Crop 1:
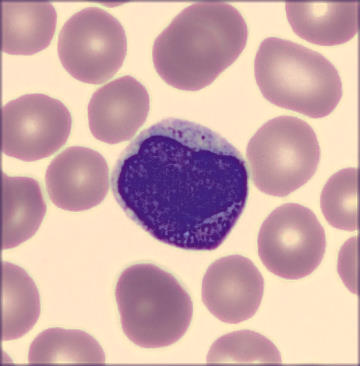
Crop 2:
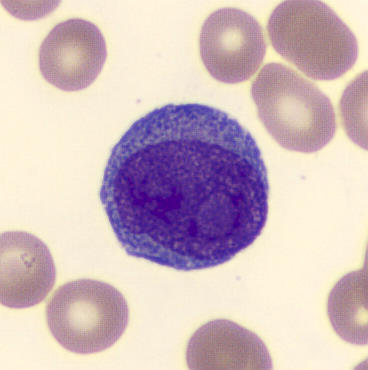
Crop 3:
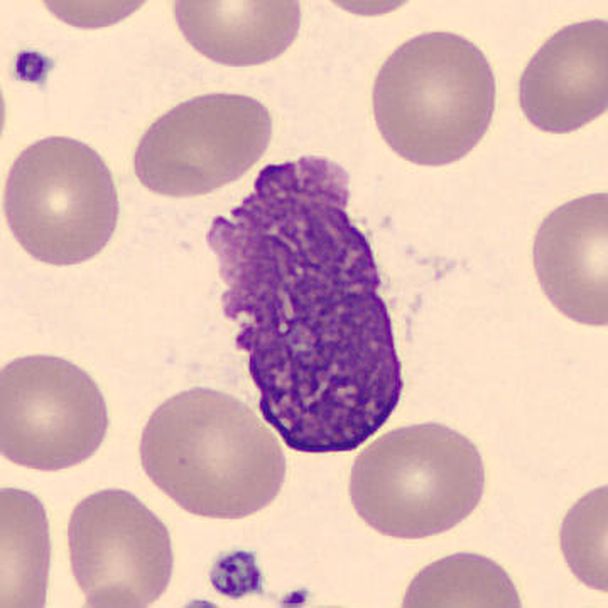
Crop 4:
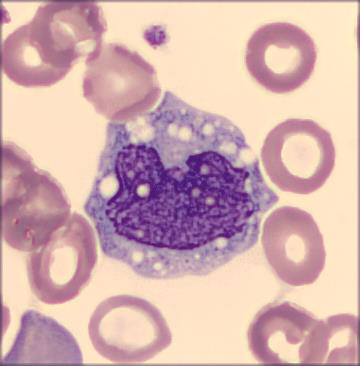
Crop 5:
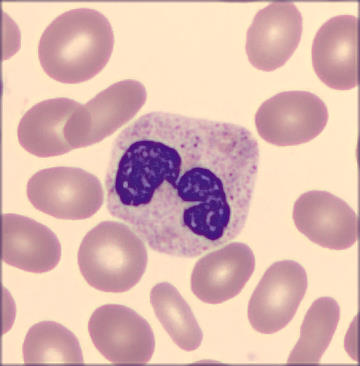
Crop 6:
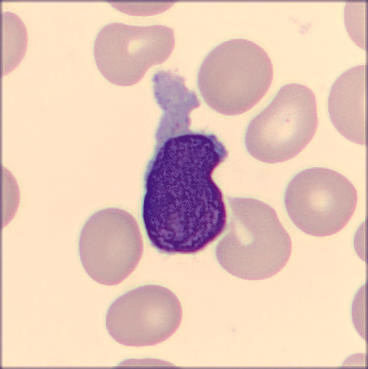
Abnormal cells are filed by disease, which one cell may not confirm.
Separate pictures from peripheral blood smears.
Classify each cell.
Crop 1: acute promyelocytic leukemia (AML-M3) cell
Crop 2: monoblast
Crop 3: lysed cell
Crop 4: monocyte
Crop 5: neutrophil
Crop 6: Sézary cell